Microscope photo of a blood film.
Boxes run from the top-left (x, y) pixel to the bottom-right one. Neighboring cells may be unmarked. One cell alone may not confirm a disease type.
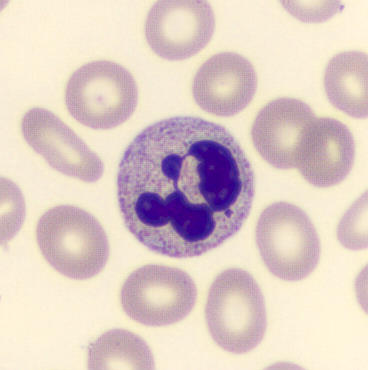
Neutrophil: (113, 112) to (258, 262)